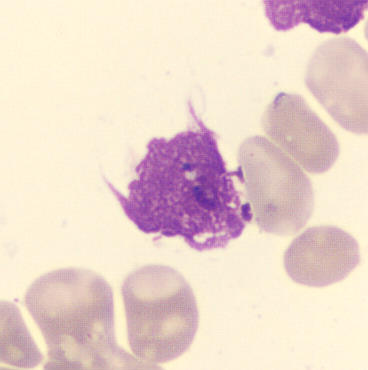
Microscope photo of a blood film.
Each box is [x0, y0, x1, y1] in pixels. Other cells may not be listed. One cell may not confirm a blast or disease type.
[113, 111, 248, 254]: lysed cell